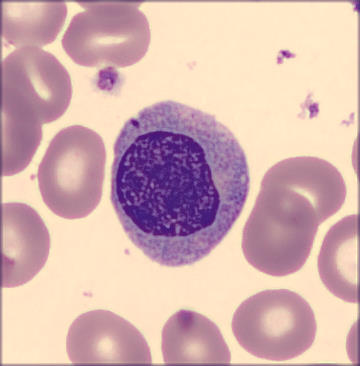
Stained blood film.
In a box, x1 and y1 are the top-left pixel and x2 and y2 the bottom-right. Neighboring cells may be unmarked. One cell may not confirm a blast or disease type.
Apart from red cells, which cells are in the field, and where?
Myelocyte: x1=106 y1=100 x2=250 y2=268